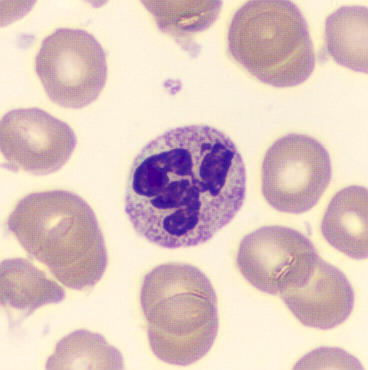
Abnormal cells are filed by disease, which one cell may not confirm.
Peripheral blood smear.
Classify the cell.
This is a neutrophil.